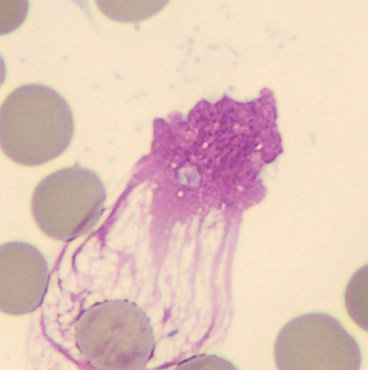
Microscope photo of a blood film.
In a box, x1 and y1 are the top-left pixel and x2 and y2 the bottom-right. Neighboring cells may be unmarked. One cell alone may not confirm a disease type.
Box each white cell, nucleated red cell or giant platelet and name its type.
Lysed cell: x1=89 y1=77 x2=292 y2=312